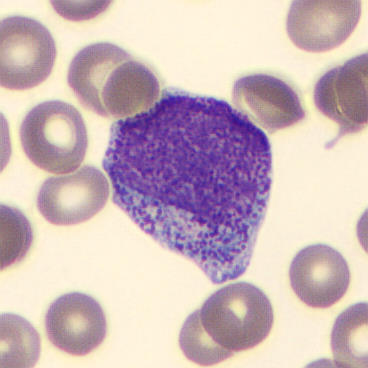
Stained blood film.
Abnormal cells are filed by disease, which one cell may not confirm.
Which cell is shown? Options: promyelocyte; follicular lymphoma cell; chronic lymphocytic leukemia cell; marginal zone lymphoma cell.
The cell is a promyelocyte.